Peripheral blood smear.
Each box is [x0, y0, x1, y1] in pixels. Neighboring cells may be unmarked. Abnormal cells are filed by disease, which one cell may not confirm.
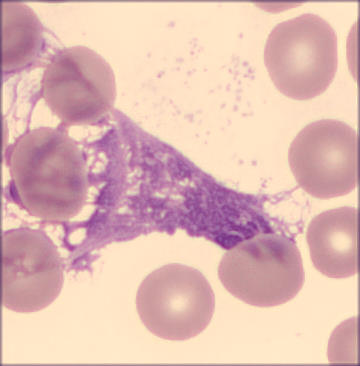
[14, 125, 312, 248]: lysed cell